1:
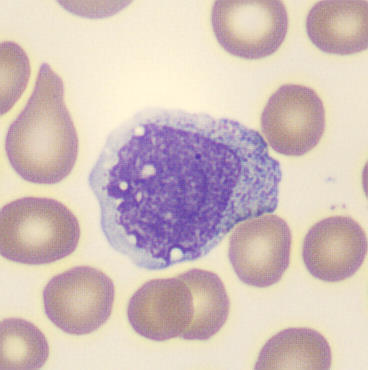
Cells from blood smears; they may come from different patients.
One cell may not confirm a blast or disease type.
Monocyte.
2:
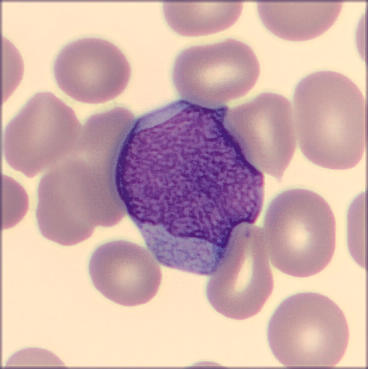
Myeloblast.
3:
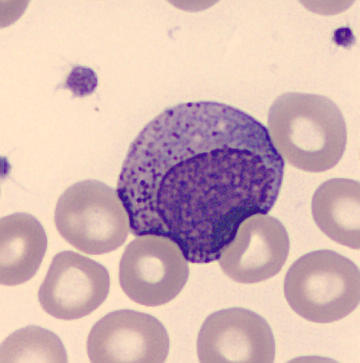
Myelocyte.
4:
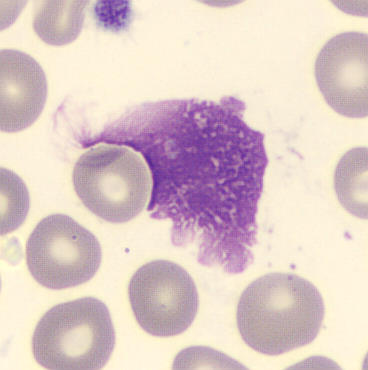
Lysed cell.